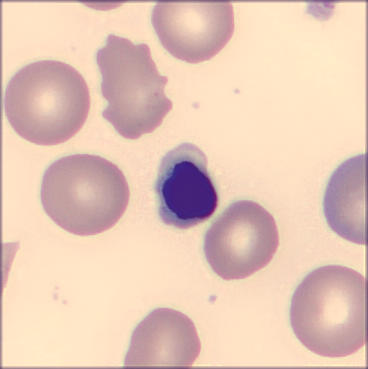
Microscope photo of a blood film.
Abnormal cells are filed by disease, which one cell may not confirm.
Erythroblast.